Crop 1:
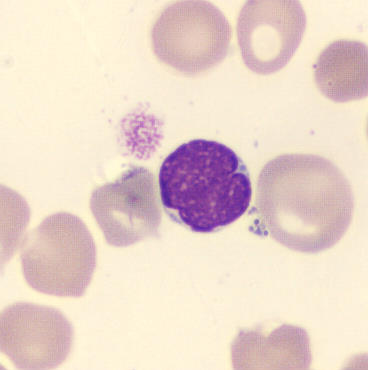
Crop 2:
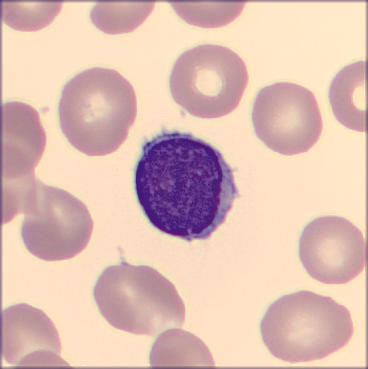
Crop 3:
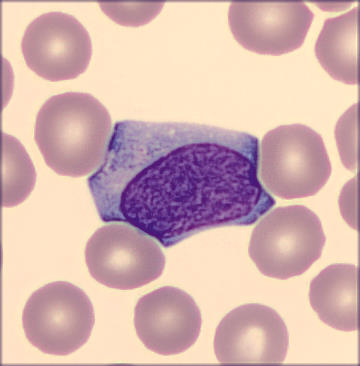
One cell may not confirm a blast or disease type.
Stained blood films; one typed cell per picture, not always from one patient.
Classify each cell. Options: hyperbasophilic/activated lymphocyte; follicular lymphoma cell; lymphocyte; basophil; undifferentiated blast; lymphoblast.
Crop 1: follicular lymphoma cell
Crop 2: lymphocyte
Crop 3: hyperbasophilic/activated lymphocyte